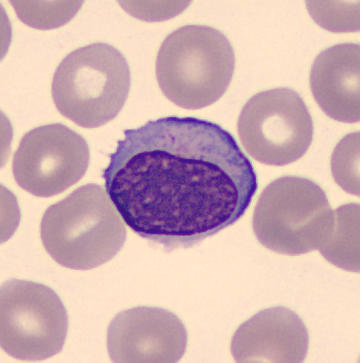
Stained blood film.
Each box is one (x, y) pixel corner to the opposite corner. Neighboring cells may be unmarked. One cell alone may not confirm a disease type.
(100, 113) to (255, 253): hyperbasophilic/activated lymphocyte